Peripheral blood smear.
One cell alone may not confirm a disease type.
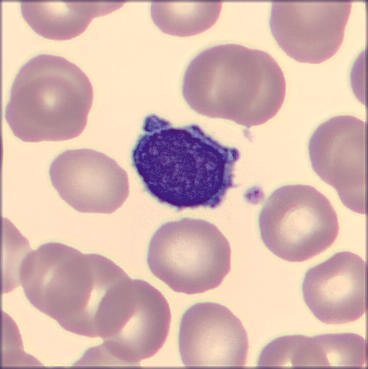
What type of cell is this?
Lymphocyte.